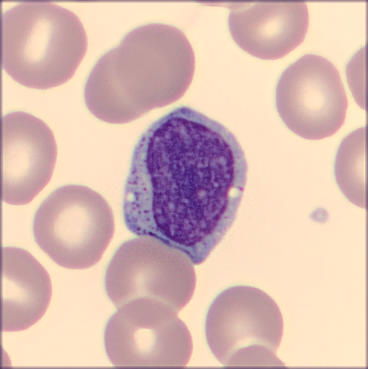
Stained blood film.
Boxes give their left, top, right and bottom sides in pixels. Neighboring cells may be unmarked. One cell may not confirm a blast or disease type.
Large granular lymphocyte: left=121, top=107, right=249, bottom=264